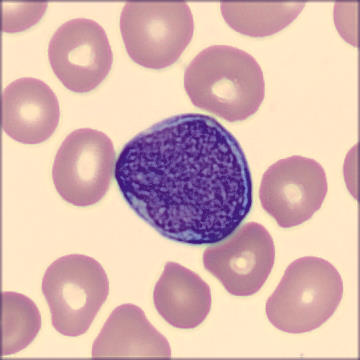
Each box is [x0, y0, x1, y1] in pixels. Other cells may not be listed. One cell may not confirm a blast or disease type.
Microscope photo of a blood film.
Undifferentiated blast: [114, 111, 254, 247]